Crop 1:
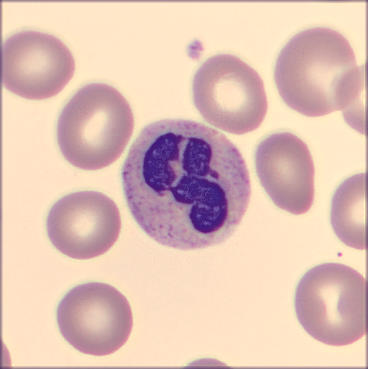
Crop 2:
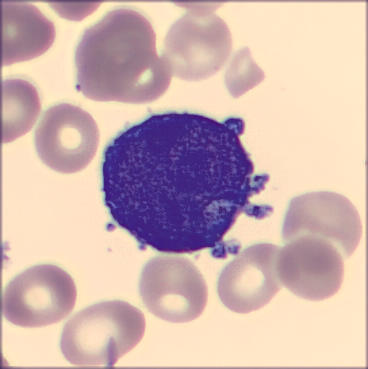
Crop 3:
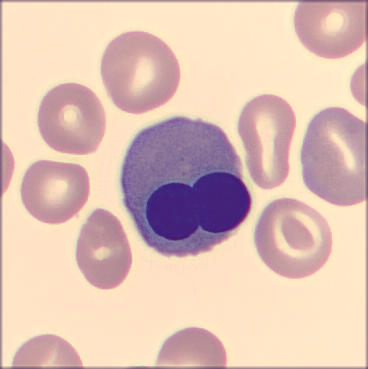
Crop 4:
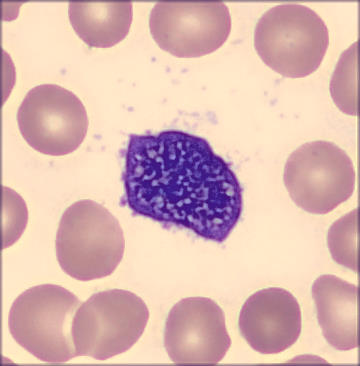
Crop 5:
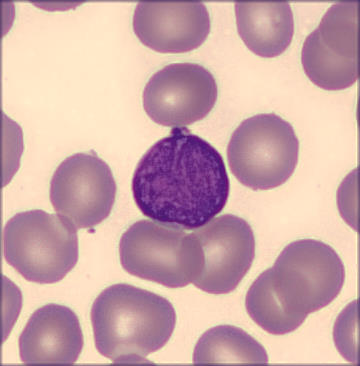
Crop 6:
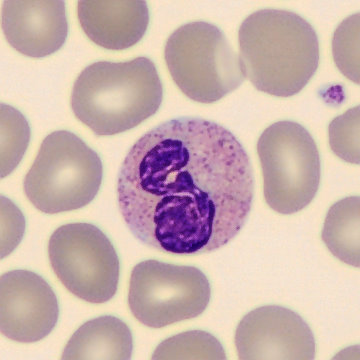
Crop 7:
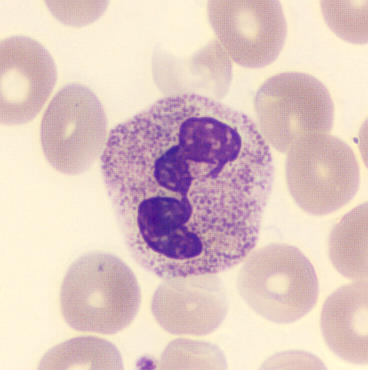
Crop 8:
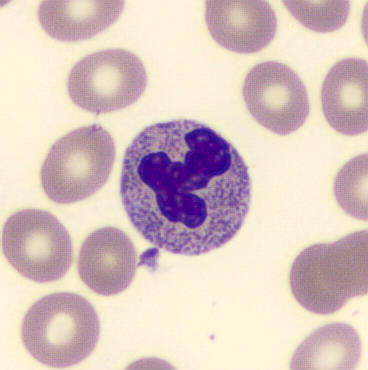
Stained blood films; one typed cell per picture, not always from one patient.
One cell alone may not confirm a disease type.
Crop 1: neutrophil
Crop 2: acute promyelocytic leukemia (AML-M3) cell
Crop 3: erythroblast
Crop 4: lysed cell
Crop 5: follicular lymphoma cell
Crop 6: neutrophil
Crop 7: neutrophil
Crop 8: neutrophil